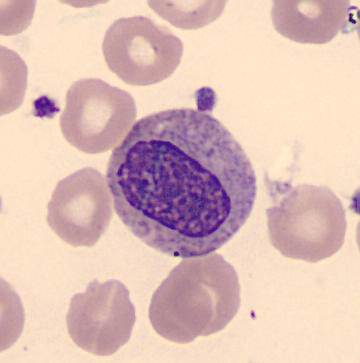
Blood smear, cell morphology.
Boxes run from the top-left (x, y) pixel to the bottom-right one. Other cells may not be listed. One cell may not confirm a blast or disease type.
(105, 108) to (257, 258): myelocyte